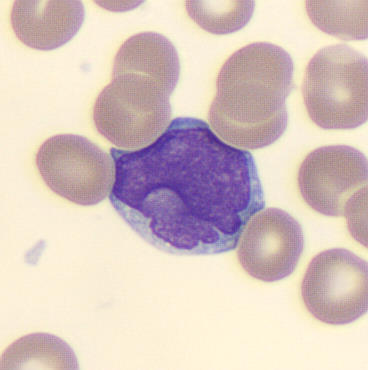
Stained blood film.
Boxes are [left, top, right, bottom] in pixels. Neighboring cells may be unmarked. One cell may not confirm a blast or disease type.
[103, 116, 268, 260]: undifferentiated blast